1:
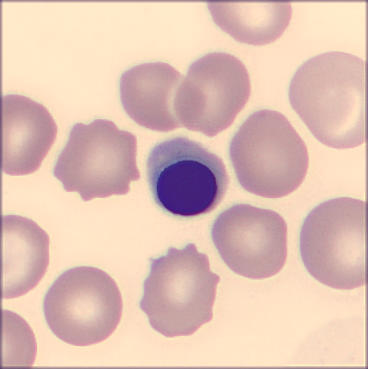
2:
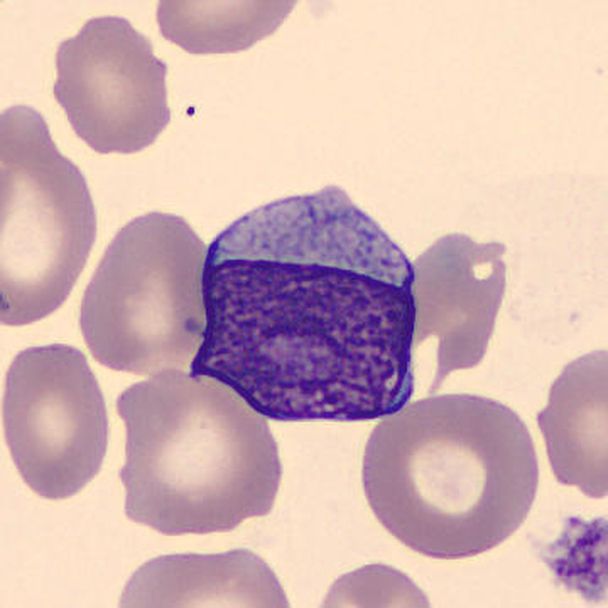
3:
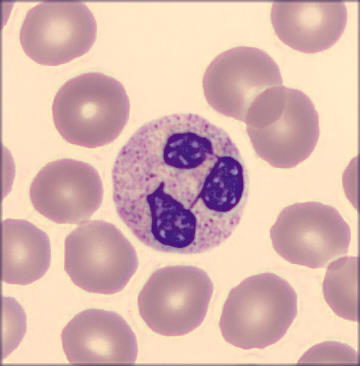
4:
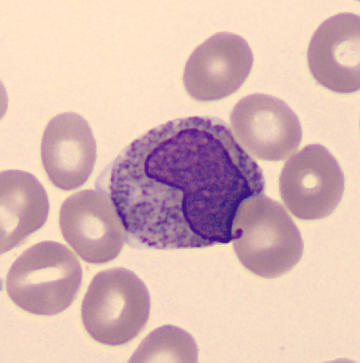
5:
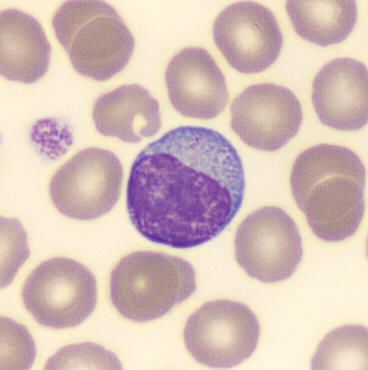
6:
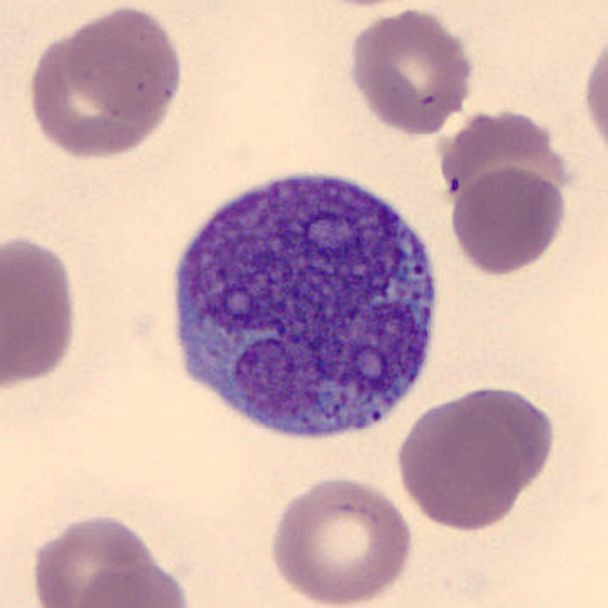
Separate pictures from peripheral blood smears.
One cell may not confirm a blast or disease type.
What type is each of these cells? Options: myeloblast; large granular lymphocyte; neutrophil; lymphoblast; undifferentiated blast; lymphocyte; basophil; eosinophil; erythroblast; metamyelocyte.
1: erythroblast
2: myeloblast
3: neutrophil
4: metamyelocyte
5: large granular lymphocyte
6: myeloblast